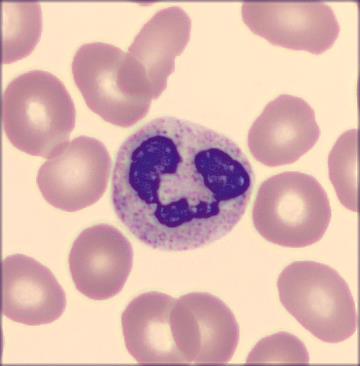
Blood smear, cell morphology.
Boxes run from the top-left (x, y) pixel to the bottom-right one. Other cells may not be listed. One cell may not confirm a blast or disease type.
(110, 115) to (254, 254): neutrophil